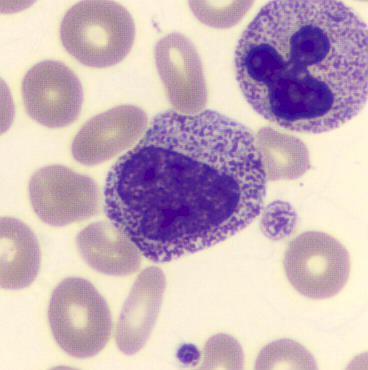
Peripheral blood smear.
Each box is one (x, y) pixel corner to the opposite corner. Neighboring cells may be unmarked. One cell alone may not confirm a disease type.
Myelocyte: (102, 105) to (268, 262)
Neutrophil: (232, 0) to (368, 137)